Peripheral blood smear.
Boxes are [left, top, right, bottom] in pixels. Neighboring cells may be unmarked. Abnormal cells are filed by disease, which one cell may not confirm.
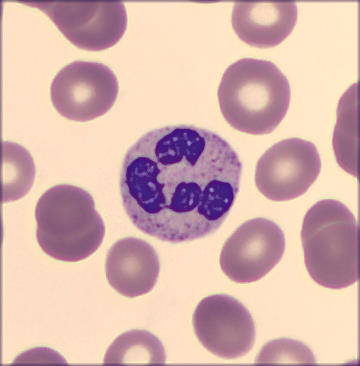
Neutrophil: [118, 123, 243, 243]